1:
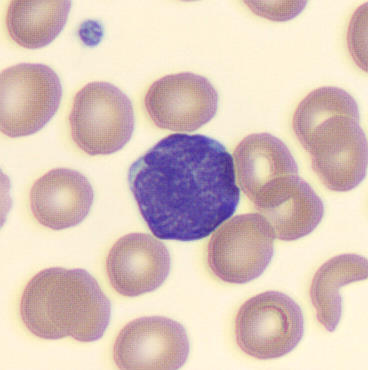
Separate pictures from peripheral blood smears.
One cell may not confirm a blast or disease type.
Lymphoblast.
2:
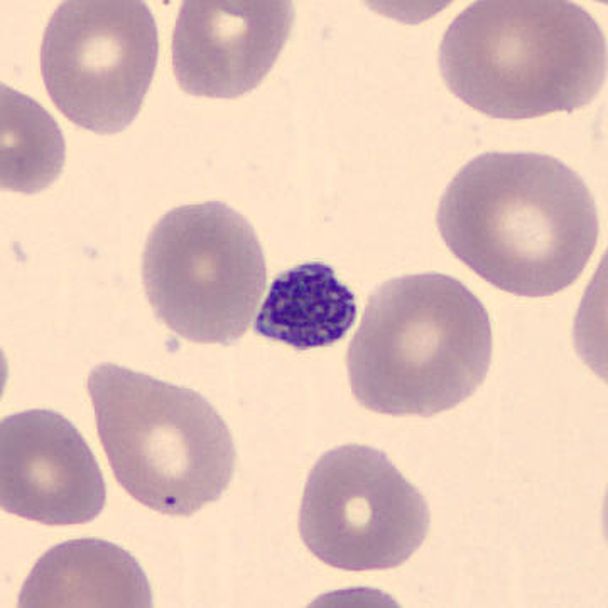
Giant platelet.
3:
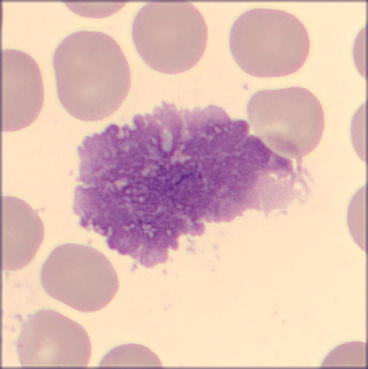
Lysed cell.
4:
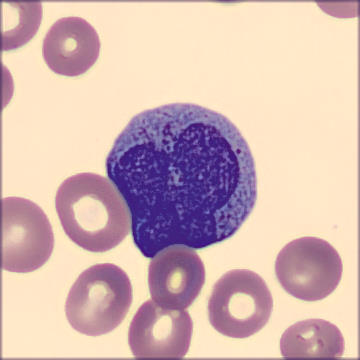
Acute promyelocytic leukemia (AML-M3) cell.